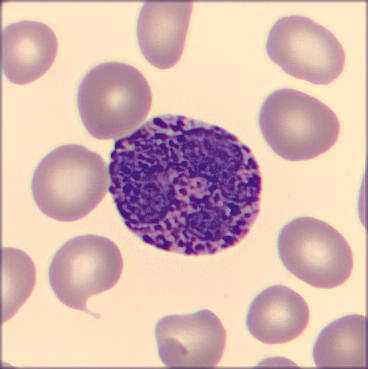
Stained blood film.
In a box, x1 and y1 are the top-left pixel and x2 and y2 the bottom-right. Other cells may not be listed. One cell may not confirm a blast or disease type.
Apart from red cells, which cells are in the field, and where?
Basophil: x1=104 y1=109 x2=262 y2=257